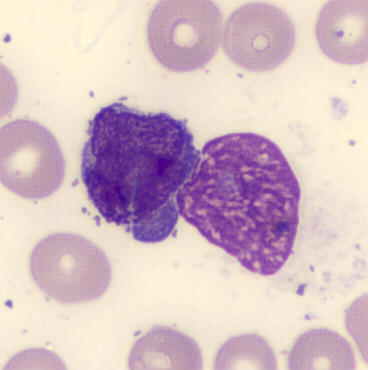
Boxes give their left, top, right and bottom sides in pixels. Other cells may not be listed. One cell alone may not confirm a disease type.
Blood smear, cell morphology.
Lymphoblast: left=77, top=99, right=201, bottom=243
Lysed cell: left=191, top=127, right=290, bottom=308